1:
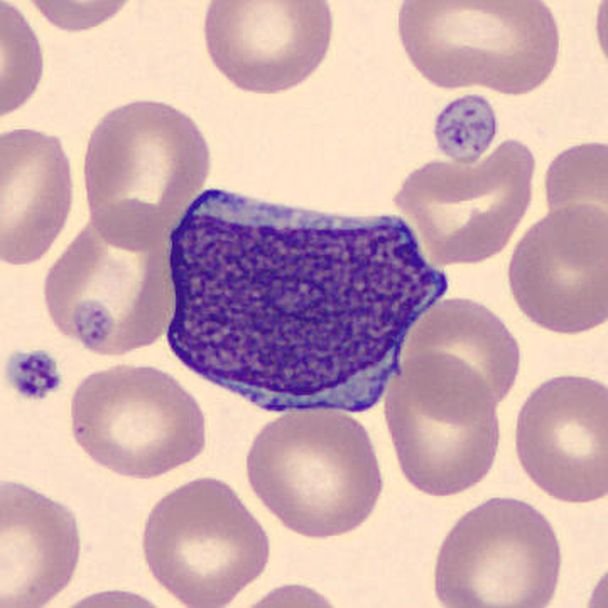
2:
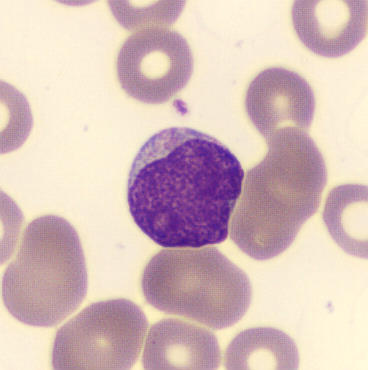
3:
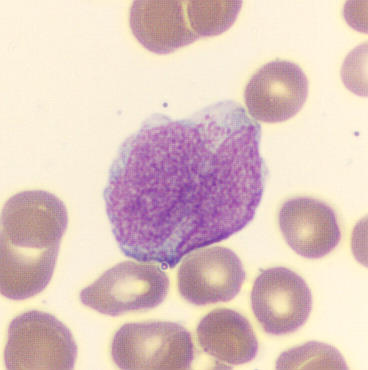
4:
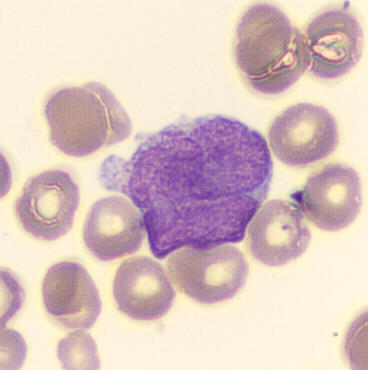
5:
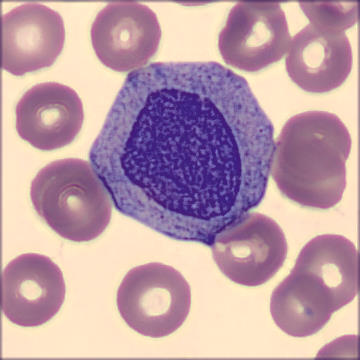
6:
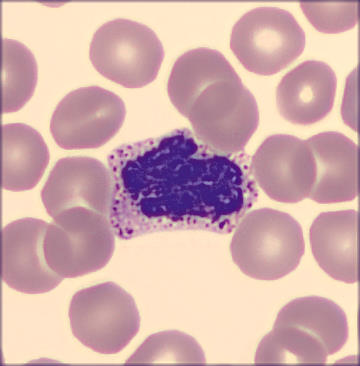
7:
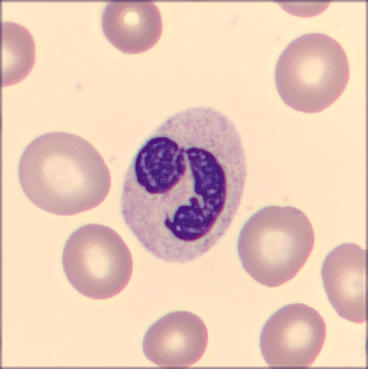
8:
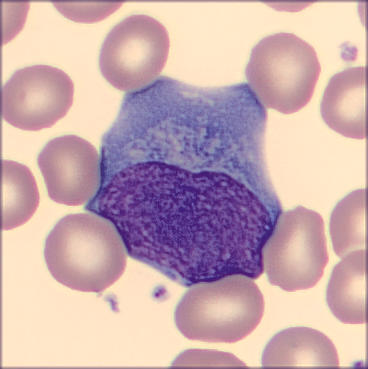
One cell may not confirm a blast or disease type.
Stained blood films; one typed cell per picture, not always from one patient.
1: myeloblast
2: myeloblast
3: acute promyelocytic leukemia (AML-M3) cell
4: acute promyelocytic leukemia (AML-M3) cell
5: acute promyelocytic leukemia (AML-M3) cell
6: basophil
7: neutrophil
8: hyperbasophilic/activated lymphocyte